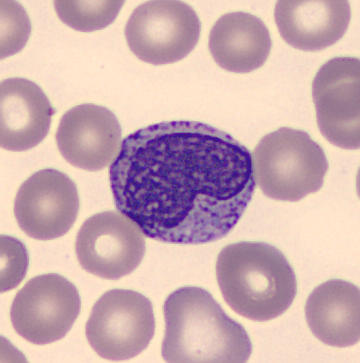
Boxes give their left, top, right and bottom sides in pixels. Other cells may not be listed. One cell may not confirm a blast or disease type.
Microscope photo of a blood film.
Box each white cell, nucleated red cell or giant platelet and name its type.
Metamyelocyte: left=107, top=116, right=257, bottom=247